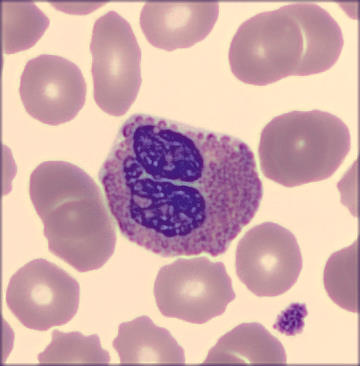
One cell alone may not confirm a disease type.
Microscope photo of a blood film.
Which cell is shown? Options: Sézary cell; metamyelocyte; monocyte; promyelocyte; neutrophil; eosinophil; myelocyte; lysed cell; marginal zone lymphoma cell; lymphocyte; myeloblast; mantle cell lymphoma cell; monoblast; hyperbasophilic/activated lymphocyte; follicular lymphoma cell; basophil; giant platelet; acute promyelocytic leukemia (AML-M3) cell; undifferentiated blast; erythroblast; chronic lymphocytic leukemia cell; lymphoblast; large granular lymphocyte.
Eosinophil.